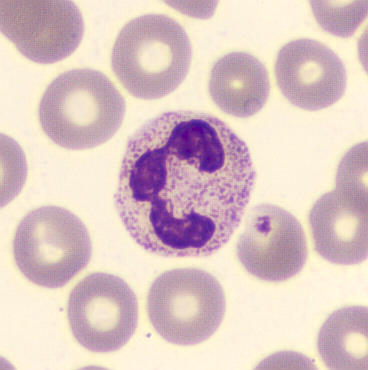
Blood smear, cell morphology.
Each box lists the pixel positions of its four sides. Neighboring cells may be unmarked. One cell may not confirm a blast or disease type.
Neutrophil: left=114, top=107, right=257, bottom=260